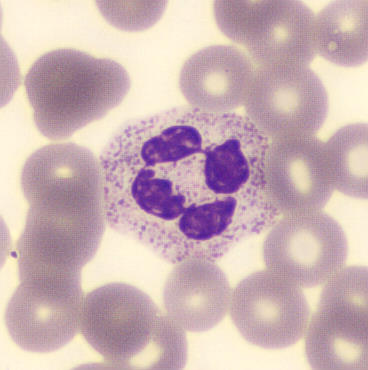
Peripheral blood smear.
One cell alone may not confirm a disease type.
Cell type: neutrophil.